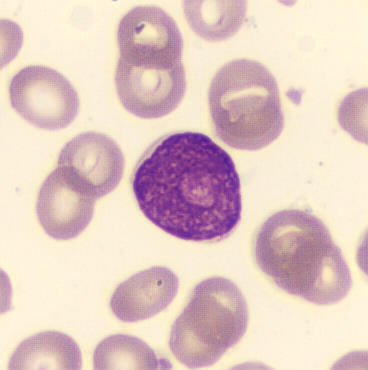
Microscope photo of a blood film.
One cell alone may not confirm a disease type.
The cell is a lymphoblast.